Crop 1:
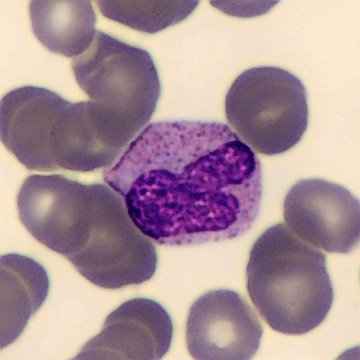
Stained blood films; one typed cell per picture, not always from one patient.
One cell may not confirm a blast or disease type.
Neutrophil.
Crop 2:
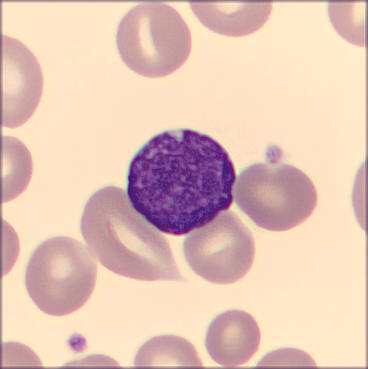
Lymphoblast.
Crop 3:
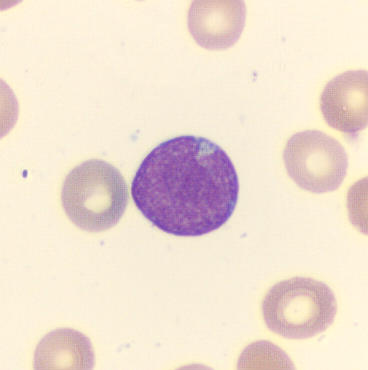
Lymphoblast.
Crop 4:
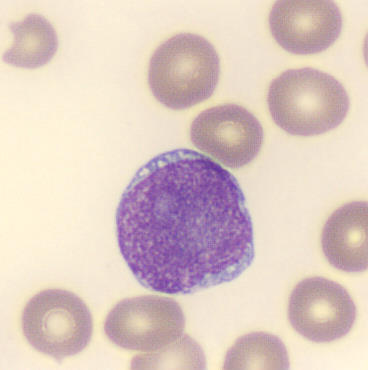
Undifferentiated blast.
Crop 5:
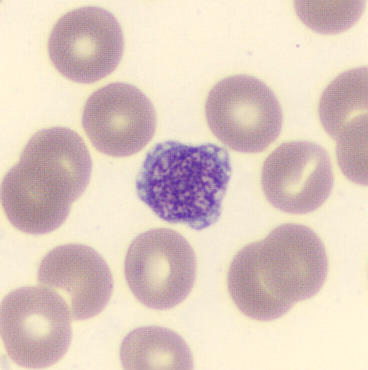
Giant platelet.
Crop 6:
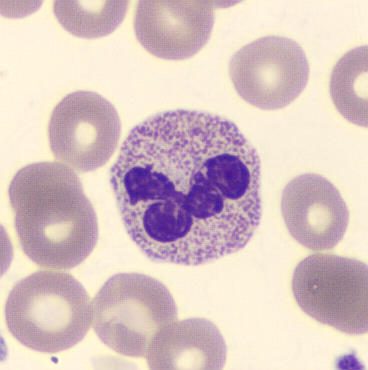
Neutrophil.
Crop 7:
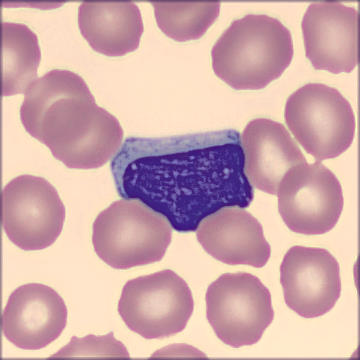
Chronic lymphocytic leukemia cell.
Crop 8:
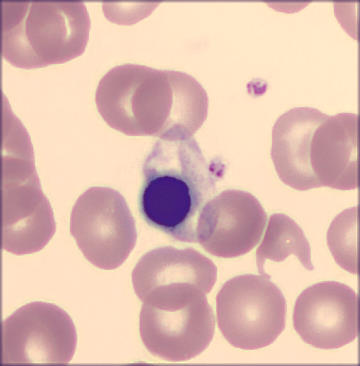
Erythroblast.